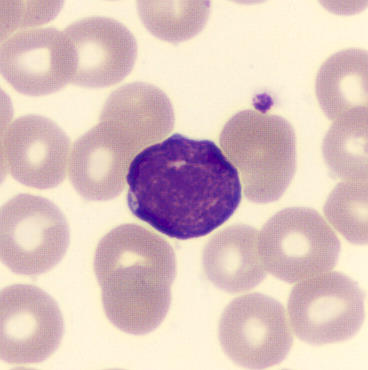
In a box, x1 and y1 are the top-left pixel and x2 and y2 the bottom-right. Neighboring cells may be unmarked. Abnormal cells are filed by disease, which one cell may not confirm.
Blood smear, cell morphology.
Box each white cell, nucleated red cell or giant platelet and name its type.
Follicular lymphoma cell: x1=126 y1=133 x2=241 y2=240